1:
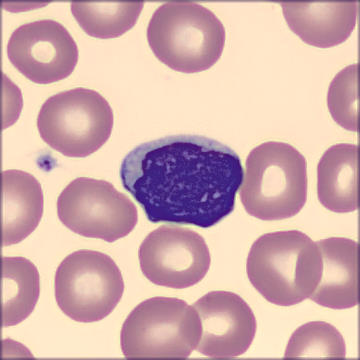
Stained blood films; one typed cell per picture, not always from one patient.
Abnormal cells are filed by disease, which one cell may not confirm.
Chronic lymphocytic leukemia cell.
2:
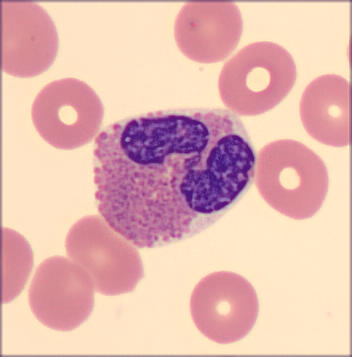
Eosinophil.